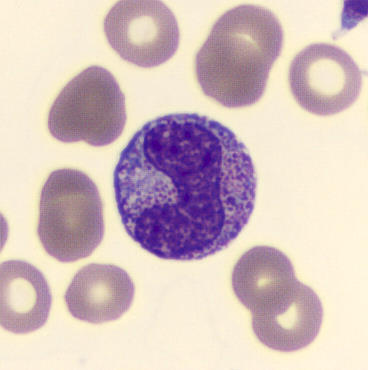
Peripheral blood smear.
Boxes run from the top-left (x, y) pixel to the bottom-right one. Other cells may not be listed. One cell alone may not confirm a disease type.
(111, 109) to (260, 262): metamyelocyte